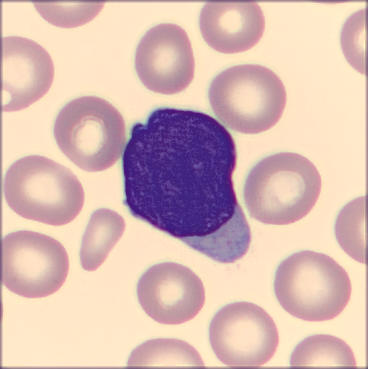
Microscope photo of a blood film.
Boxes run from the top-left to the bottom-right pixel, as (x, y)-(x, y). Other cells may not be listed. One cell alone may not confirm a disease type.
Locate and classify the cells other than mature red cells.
Sézary cell: (120, 103)-(250, 263)